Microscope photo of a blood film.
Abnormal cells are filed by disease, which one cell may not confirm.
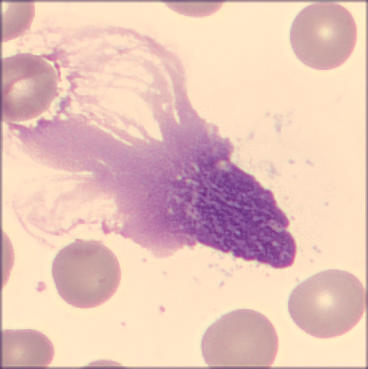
Cell type: lysed cell.